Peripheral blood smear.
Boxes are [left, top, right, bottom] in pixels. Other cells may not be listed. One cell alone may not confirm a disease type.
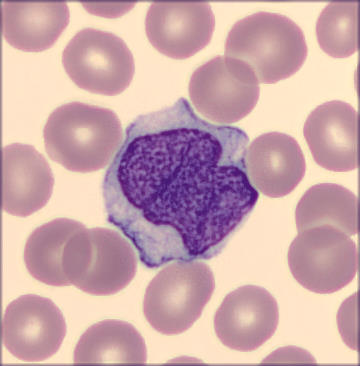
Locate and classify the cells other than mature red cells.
Monocyte: [100, 100, 259, 269]